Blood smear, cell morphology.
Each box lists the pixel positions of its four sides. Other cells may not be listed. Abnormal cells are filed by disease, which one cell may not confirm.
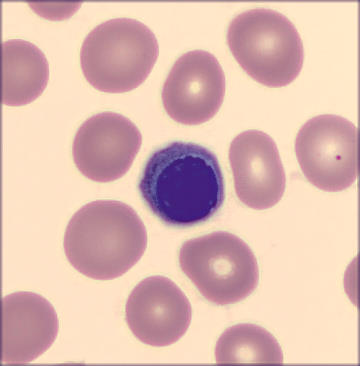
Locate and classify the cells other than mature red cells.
Erythroblast: left=137, top=139, right=227, bottom=226